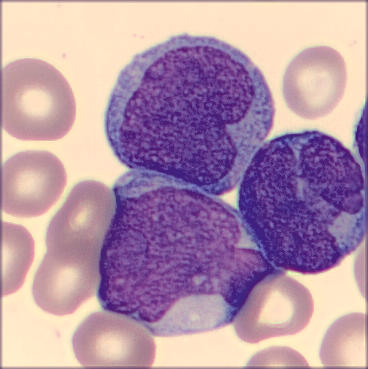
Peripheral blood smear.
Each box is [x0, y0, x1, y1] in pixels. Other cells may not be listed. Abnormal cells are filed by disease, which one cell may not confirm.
3 cells are marked: monoblast (3).
Monoblast: [94, 171, 259, 338]
Monoblast: [101, 33, 275, 195]
Monoblast: [235, 126, 367, 274]